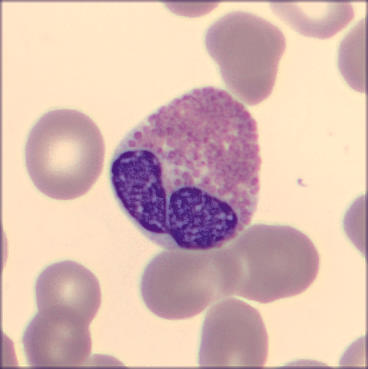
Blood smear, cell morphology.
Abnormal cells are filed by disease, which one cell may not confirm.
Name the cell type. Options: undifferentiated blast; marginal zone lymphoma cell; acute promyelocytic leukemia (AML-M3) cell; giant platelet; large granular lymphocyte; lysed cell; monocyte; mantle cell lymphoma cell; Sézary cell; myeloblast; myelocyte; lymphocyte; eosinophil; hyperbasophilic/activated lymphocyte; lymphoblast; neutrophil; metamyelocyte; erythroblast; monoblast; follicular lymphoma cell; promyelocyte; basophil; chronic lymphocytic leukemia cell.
Eosinophil.